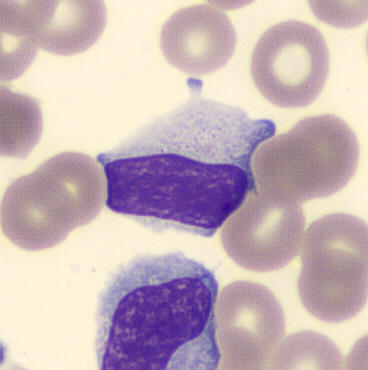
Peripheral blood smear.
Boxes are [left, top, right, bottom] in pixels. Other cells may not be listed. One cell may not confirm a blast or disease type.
[88, 258, 243, 350]: hyperbasophilic/activated lymphocyte
[97, 99, 271, 240]: hyperbasophilic/activated lymphocyte